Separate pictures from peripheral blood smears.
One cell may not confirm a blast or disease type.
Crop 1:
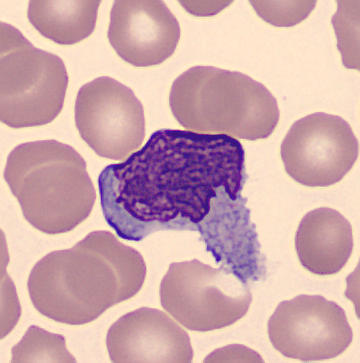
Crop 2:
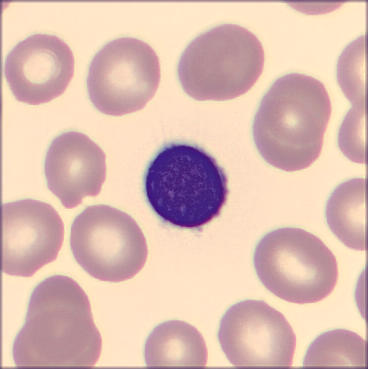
Crop 1: hyperbasophilic/activated lymphocyte
Crop 2: chronic lymphocytic leukemia cell